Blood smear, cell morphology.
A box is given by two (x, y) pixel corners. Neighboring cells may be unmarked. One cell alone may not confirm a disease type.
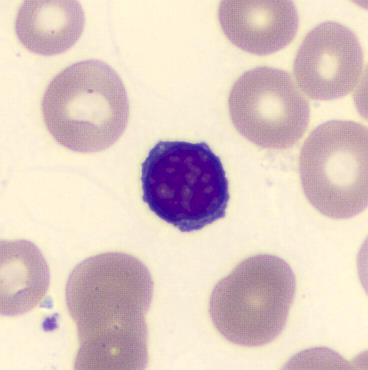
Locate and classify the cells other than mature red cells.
Lymphocyte: (139, 135)-(231, 233)